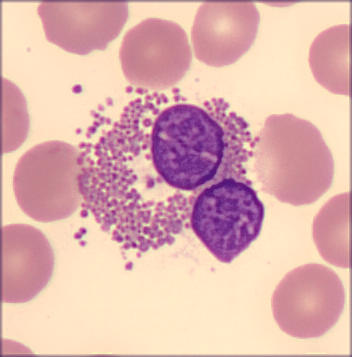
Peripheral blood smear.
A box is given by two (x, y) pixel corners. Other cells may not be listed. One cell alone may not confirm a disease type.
Eosinophil: (76, 84)-(257, 286)
Eosinophil: (149, 97)-(254, 193)